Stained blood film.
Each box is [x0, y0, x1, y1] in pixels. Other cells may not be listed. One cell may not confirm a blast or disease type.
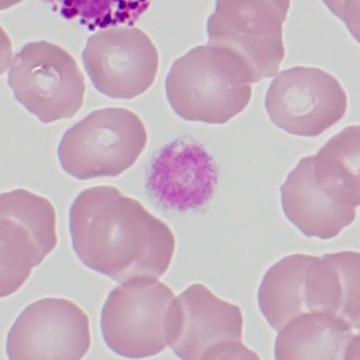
[145, 132, 220, 214]: giant platelet